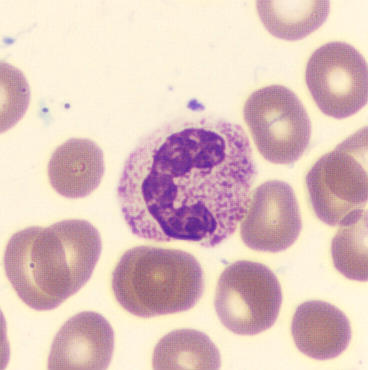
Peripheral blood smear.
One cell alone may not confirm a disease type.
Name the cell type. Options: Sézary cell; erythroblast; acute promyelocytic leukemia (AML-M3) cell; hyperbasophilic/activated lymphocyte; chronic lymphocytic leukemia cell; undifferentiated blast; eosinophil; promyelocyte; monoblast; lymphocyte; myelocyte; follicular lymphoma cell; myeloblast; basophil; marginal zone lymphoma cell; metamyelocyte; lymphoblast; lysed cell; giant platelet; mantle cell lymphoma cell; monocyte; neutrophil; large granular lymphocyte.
The cell is a neutrophil.